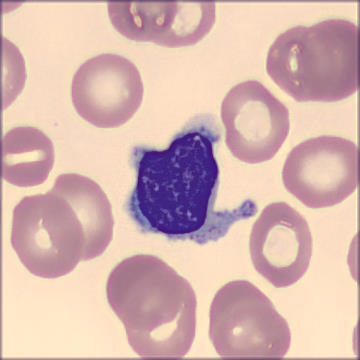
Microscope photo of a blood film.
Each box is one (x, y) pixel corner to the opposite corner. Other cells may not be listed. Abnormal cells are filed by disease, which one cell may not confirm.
(127, 114) to (222, 244): large granular lymphocyte